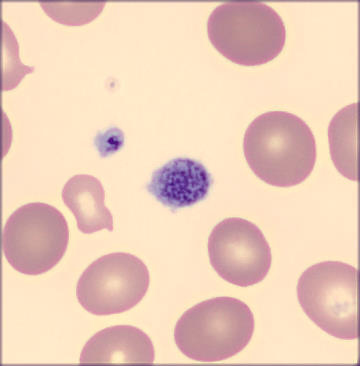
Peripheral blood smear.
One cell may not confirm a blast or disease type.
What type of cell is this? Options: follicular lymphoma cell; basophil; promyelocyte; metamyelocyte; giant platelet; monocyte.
This is a giant platelet.